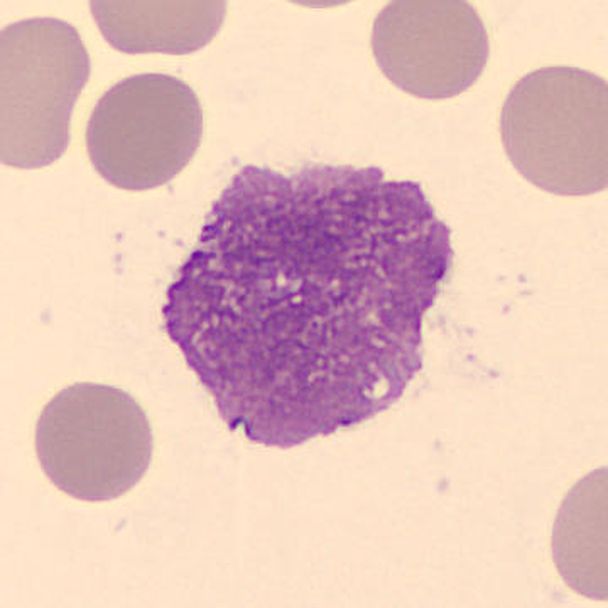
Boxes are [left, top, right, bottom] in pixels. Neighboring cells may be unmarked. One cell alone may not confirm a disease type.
Stained blood film.
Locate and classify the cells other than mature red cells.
Lysed cell: [160, 159, 456, 449]